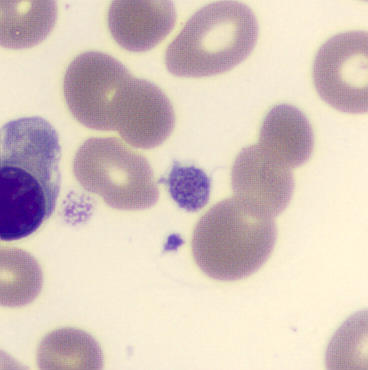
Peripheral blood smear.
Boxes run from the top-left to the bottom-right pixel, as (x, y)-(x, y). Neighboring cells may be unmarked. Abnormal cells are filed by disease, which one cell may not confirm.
(155, 133)-(218, 259): giant platelet